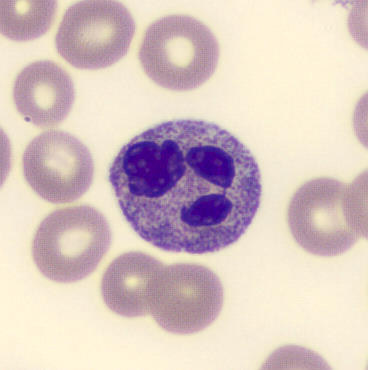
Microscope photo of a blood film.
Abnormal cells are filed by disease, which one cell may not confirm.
Neutrophil.